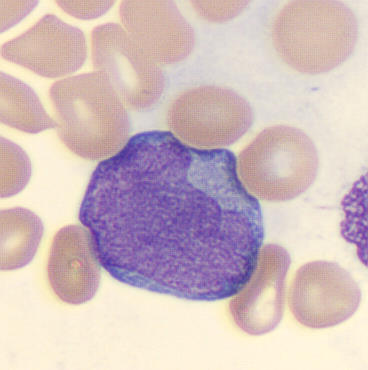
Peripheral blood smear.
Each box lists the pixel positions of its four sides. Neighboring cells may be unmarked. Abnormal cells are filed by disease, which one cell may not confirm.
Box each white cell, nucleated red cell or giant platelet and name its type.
Myeloblast: left=75, top=124, right=268, bottom=305